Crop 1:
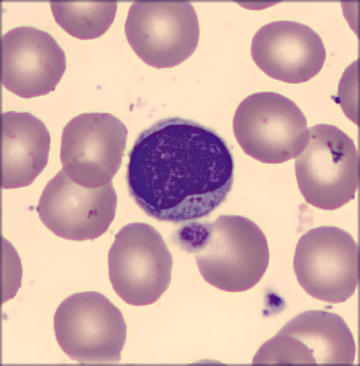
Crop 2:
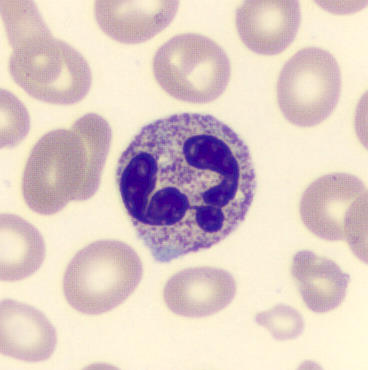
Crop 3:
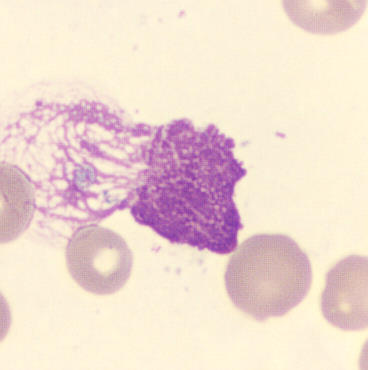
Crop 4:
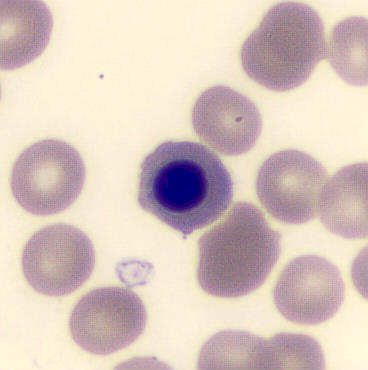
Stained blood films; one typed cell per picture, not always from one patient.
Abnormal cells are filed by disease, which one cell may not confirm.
Crop 1: large granular lymphocyte
Crop 2: neutrophil
Crop 3: lysed cell
Crop 4: erythroblast